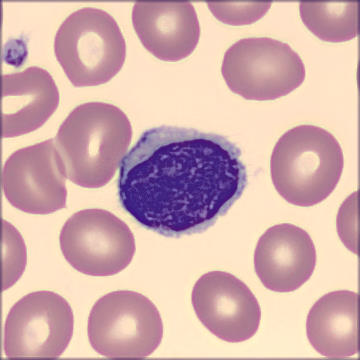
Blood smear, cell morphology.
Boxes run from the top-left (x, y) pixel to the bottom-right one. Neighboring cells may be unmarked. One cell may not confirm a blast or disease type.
Chronic lymphocytic leukemia cell: (118, 121) to (248, 239)